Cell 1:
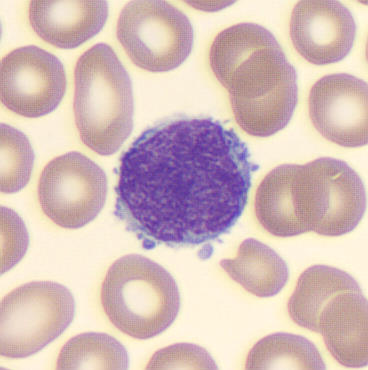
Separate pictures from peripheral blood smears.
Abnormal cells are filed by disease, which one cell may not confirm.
Mantle cell lymphoma cell.
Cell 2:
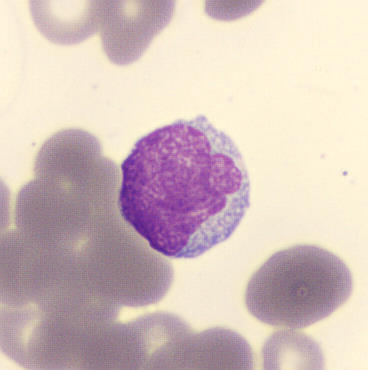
Undifferentiated blast.
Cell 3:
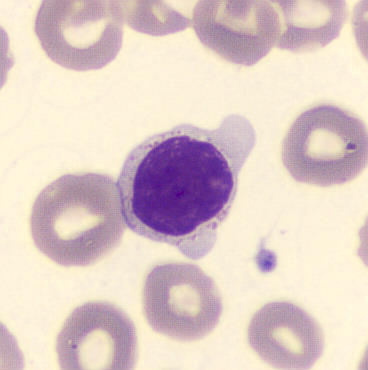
Large granular lymphocyte.
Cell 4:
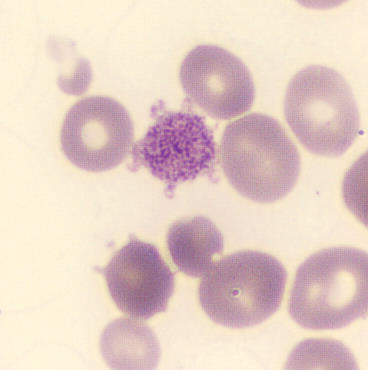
Giant platelet.
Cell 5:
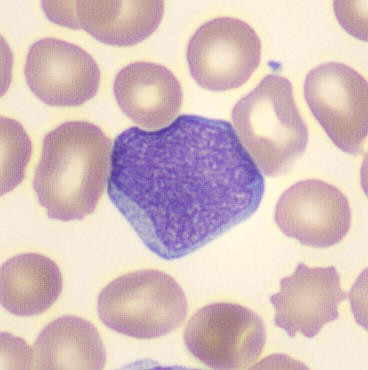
Undifferentiated blast.
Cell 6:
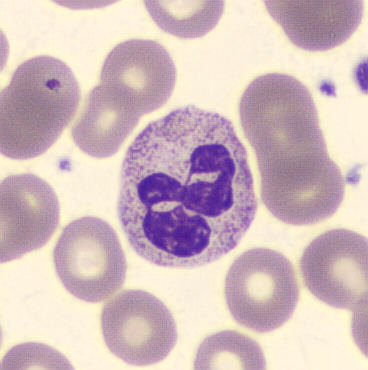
Neutrophil.